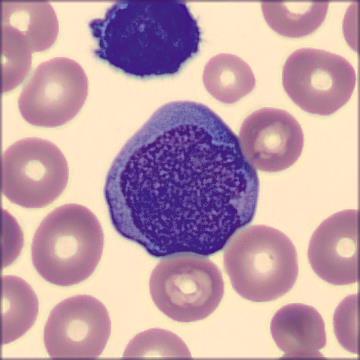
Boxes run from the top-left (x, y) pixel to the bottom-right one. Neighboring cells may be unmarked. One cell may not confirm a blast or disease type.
Peripheral blood smear.
Lymphocyte: (71, 5) to (206, 76)
Acute promyelocytic leukemia (AML-M3) cell: (102, 101) to (261, 259)